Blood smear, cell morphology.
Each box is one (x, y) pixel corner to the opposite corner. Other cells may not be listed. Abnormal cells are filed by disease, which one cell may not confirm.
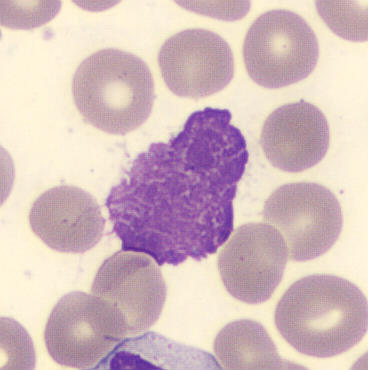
Lysed cell: (103, 105) to (250, 269)